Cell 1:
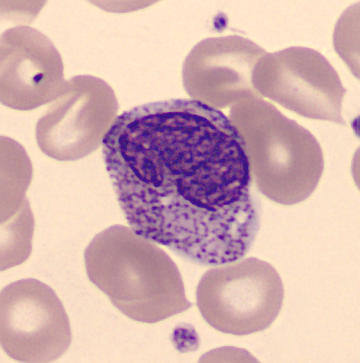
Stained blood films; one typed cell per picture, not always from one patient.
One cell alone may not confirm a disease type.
Metamyelocyte.
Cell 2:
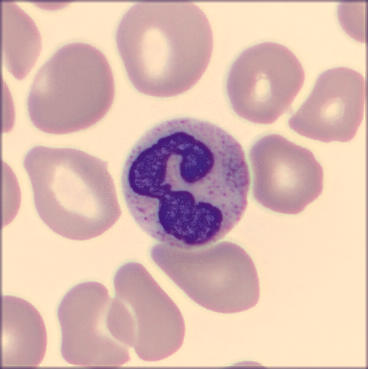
Neutrophil.
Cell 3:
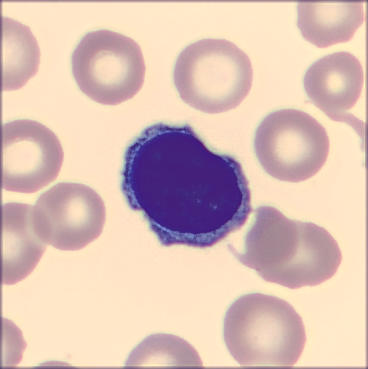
Sézary cell.
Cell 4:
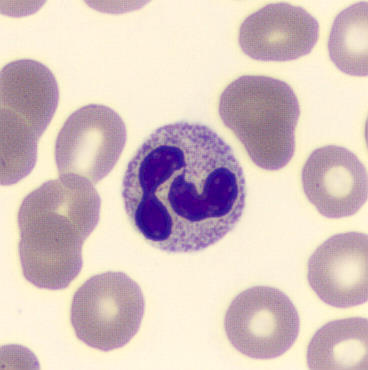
Neutrophil.
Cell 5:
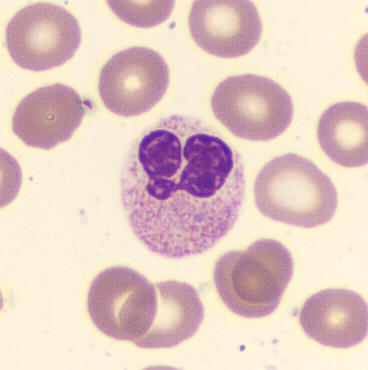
Neutrophil.
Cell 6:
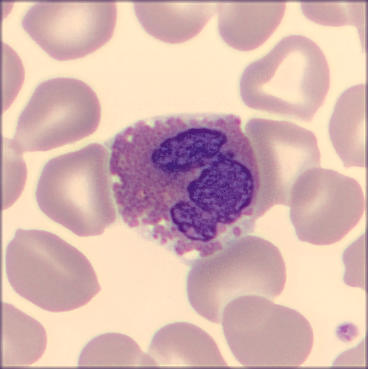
Eosinophil.